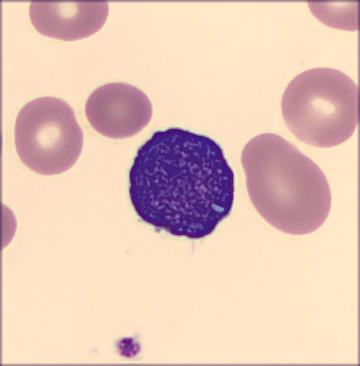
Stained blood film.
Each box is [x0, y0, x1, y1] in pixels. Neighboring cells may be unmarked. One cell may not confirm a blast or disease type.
[127, 125, 236, 239]: lymphoblast